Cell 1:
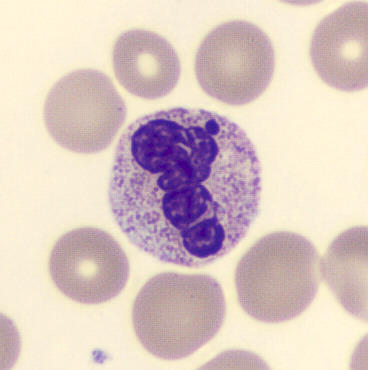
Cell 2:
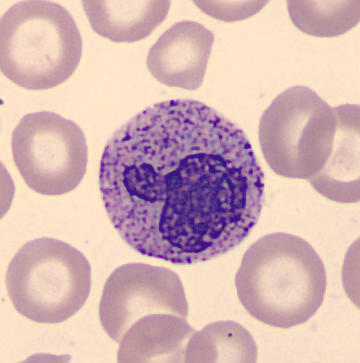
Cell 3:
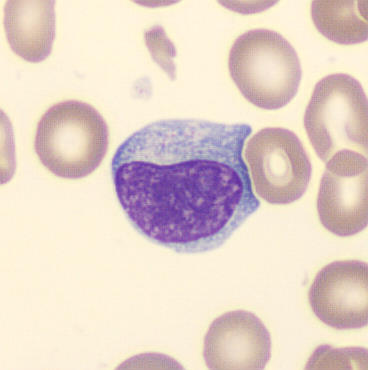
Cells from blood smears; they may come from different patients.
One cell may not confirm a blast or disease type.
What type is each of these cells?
Cell 1: neutrophil
Cell 2: metamyelocyte
Cell 3: hyperbasophilic/activated lymphocyte